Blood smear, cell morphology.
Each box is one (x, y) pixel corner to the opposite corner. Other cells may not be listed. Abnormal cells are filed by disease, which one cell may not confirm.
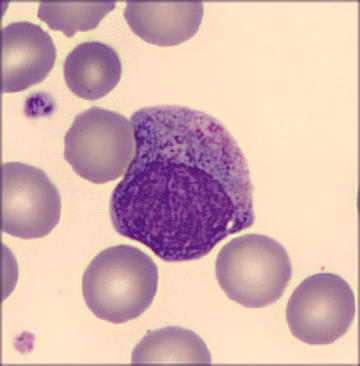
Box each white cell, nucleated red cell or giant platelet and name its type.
Myelocyte: (108, 105) to (254, 263)